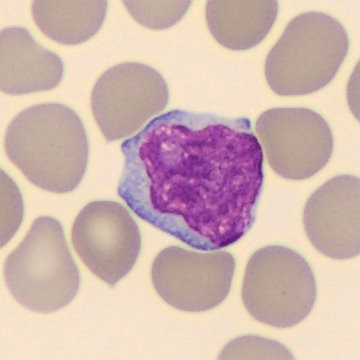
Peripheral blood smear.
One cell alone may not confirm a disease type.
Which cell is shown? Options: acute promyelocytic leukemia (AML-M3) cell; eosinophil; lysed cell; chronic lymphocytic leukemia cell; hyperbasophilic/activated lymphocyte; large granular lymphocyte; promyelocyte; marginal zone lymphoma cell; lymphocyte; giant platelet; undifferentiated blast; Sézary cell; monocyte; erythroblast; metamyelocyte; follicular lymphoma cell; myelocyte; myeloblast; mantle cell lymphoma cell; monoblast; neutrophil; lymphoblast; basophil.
This is a chronic lymphocytic leukemia cell.